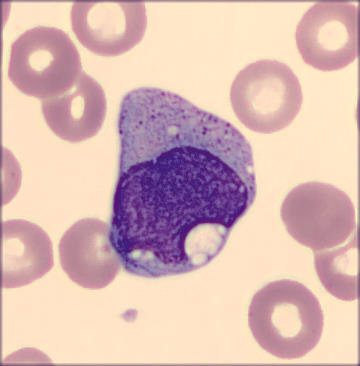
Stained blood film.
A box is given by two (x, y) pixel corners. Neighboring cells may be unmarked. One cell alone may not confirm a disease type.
(106, 86)-(256, 282): monocyte